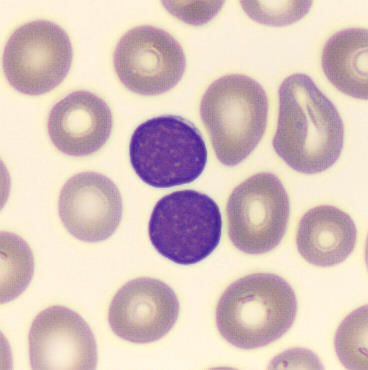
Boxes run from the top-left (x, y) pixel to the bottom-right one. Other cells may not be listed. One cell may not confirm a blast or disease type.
Peripheral blood smear.
(126, 111) to (207, 189): follicular lymphoma cell
(145, 187) to (222, 266): follicular lymphoma cell